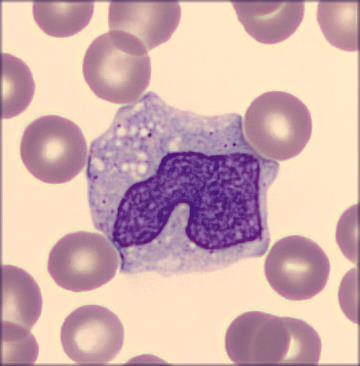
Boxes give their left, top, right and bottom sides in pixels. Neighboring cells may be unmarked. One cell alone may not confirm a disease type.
Blood smear, cell morphology.
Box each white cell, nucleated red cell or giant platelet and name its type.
Monocyte: left=82, top=91, right=279, bottom=278